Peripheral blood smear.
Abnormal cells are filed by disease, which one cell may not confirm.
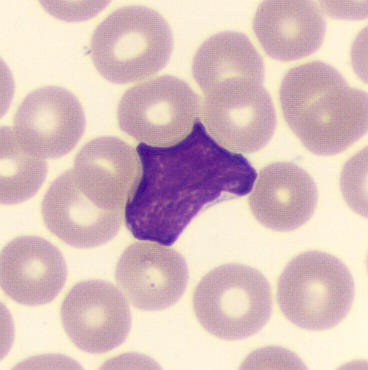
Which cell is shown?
Follicular lymphoma cell.